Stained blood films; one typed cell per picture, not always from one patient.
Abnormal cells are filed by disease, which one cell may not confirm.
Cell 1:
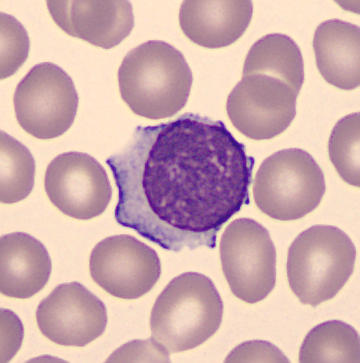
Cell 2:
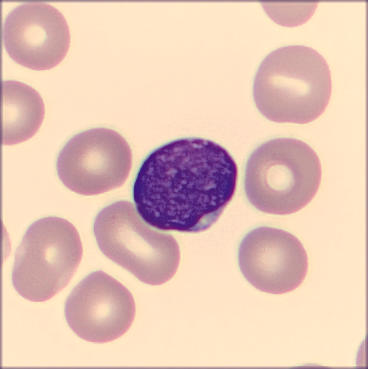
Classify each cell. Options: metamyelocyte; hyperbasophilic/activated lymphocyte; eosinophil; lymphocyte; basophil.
Cell 1: hyperbasophilic/activated lymphocyte
Cell 2: lymphocyte